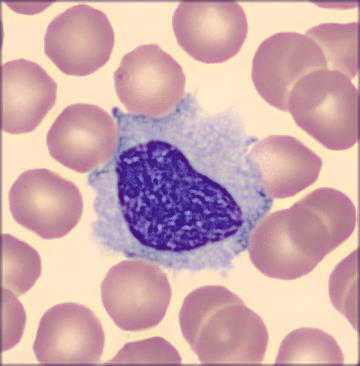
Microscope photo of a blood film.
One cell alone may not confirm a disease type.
The cell is a marginal zone lymphoma cell.